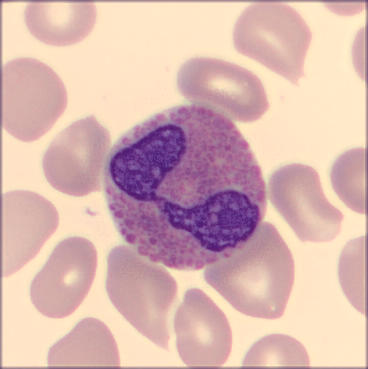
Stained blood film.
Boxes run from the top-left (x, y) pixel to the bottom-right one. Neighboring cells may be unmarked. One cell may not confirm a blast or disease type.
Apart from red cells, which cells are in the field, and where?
Eosinophil: (102, 104) to (266, 271)